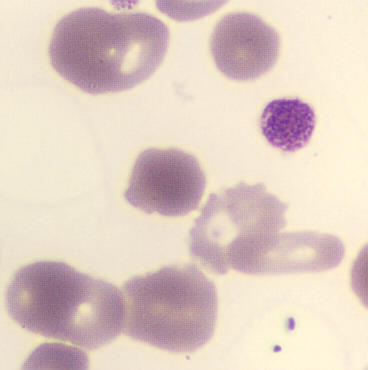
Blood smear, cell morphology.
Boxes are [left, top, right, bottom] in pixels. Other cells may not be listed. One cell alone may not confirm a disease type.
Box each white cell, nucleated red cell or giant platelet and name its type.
Giant platelet: [250, 84, 332, 151]